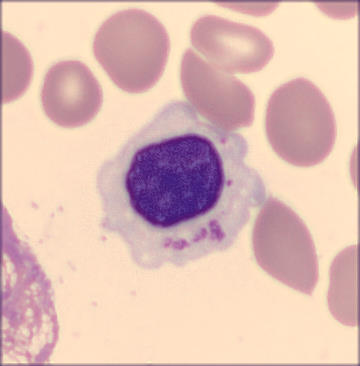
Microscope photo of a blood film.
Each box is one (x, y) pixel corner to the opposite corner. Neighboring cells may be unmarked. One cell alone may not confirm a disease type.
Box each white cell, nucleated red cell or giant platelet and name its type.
Lysed cell: (0, 221) to (57, 364)
Large granular lymphocyte: (95, 101) to (259, 270)